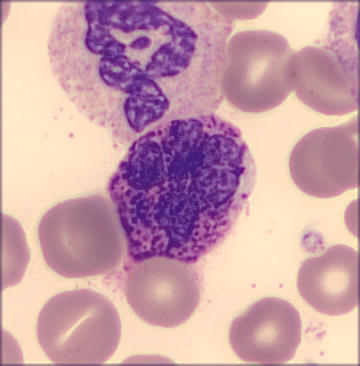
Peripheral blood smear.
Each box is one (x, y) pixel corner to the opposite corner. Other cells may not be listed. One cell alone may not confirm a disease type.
Acute promyelocytic leukemia (AML-M3) cell: (22, 5) to (235, 99)
Basophil: (106, 112) to (256, 265)